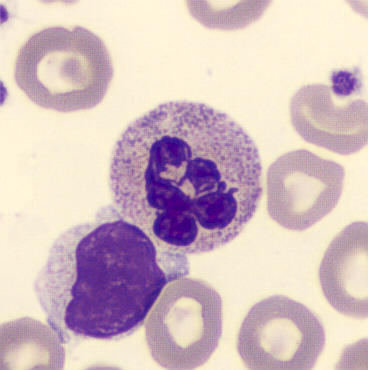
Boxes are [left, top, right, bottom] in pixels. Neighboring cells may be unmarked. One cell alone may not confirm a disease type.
Peripheral blood smear.
[107, 98, 264, 257]: neutrophil